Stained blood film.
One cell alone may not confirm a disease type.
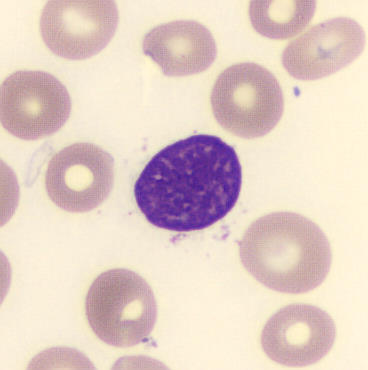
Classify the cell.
This is a lysed cell.